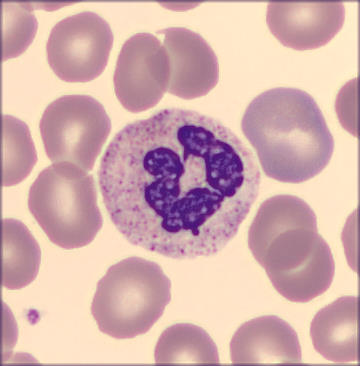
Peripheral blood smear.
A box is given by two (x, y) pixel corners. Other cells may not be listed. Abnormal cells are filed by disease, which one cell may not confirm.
Neutrophil: (98, 104)-(258, 260)